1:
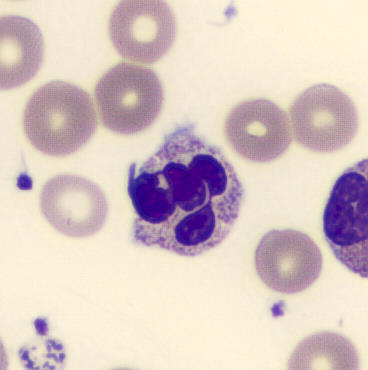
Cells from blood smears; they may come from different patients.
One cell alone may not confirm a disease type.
Neutrophil.
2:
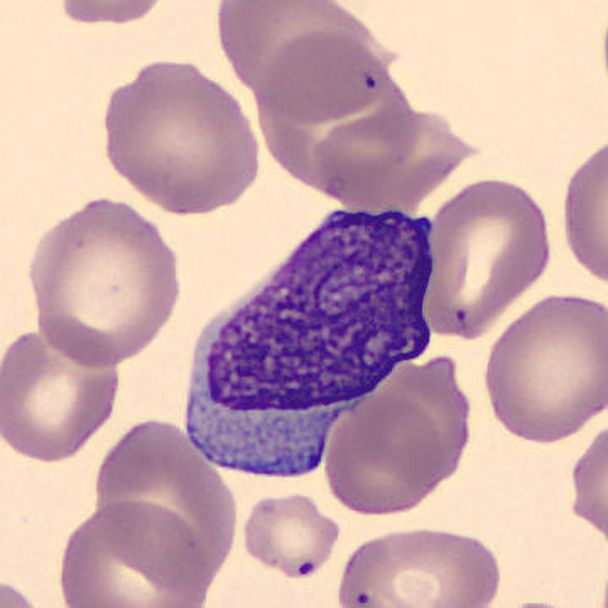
Myeloblast.